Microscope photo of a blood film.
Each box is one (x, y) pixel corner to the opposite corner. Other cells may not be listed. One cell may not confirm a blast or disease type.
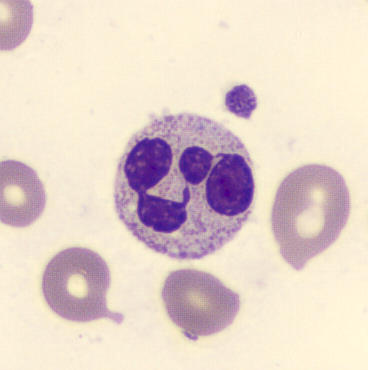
Neutrophil: (113, 110) to (257, 262)